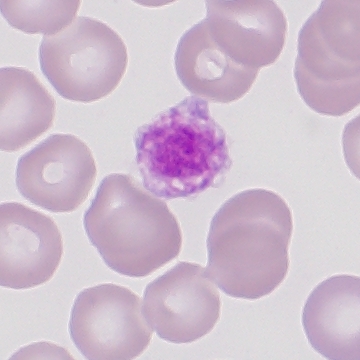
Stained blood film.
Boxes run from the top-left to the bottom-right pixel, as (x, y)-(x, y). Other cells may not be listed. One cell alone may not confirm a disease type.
(131, 94)-(233, 200): giant platelet